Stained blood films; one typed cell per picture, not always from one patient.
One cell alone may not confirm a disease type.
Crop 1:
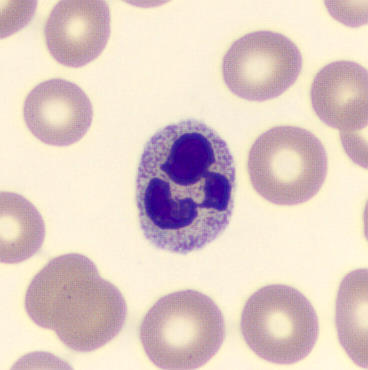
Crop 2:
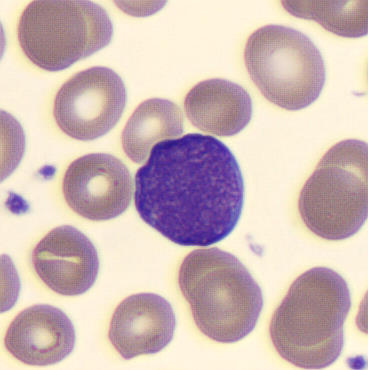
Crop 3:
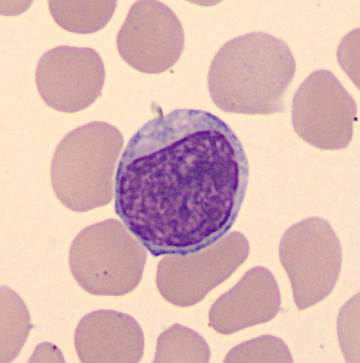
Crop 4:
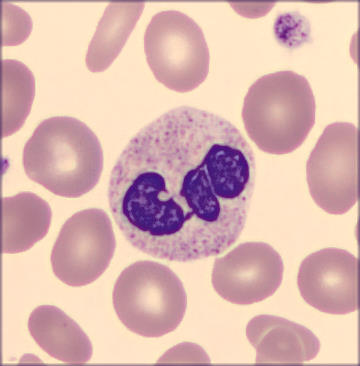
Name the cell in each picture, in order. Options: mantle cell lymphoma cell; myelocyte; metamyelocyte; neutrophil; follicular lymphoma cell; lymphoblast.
Crop 1: neutrophil
Crop 2: lymphoblast
Crop 3: mantle cell lymphoma cell
Crop 4: neutrophil